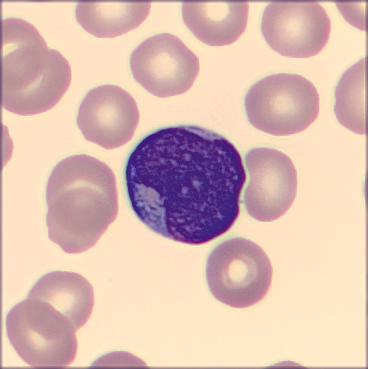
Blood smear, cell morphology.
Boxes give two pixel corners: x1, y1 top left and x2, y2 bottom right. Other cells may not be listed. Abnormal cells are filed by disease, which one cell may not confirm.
x1=122 y1=121 x2=246 y2=246: lymphoblast